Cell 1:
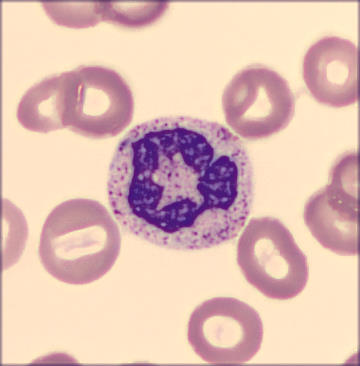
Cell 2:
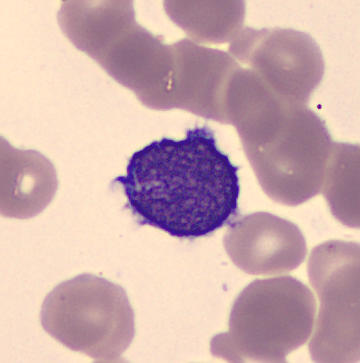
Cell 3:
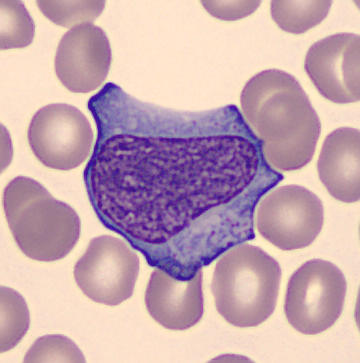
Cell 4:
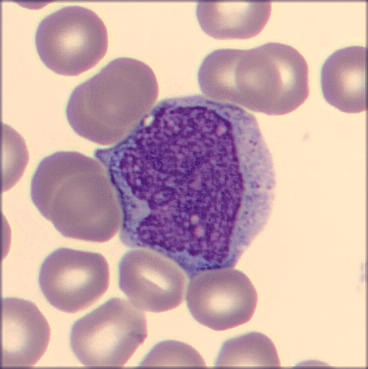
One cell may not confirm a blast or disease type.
Cells from blood smears; they may come from different patients.
Cell 1: neutrophil
Cell 2: acute promyelocytic leukemia (AML-M3) cell
Cell 3: hyperbasophilic/activated lymphocyte
Cell 4: monocyte